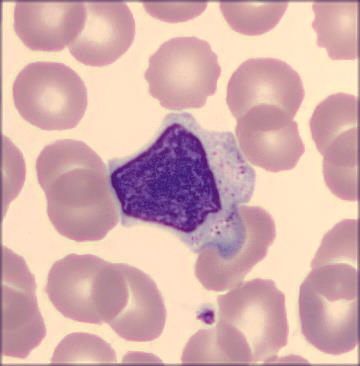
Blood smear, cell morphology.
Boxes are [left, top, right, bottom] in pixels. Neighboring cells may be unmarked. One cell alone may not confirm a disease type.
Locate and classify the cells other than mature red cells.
Large granular lymphocyte: [107, 113, 254, 254]